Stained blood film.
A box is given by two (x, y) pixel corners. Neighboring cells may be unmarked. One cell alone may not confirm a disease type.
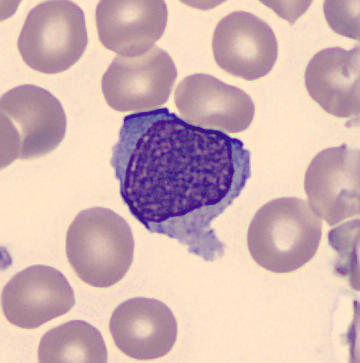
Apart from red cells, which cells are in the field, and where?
Hyperbasophilic/activated lymphocyte: (111, 106)-(252, 260)